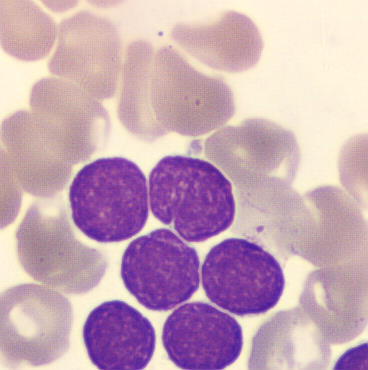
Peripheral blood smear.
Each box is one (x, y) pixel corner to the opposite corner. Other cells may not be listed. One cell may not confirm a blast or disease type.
(67, 154) to (151, 243): follicular lymphoma cell
(74, 304) to (142, 370): follicular lymphoma cell
(118, 228) to (200, 312): follicular lymphoma cell
(146, 151) to (237, 241): follicular lymphoma cell
(158, 300) to (245, 369): follicular lymphoma cell
(198, 235) to (288, 315): follicular lymphoma cell
6 cells are marked: follicular lymphoma cell (6).